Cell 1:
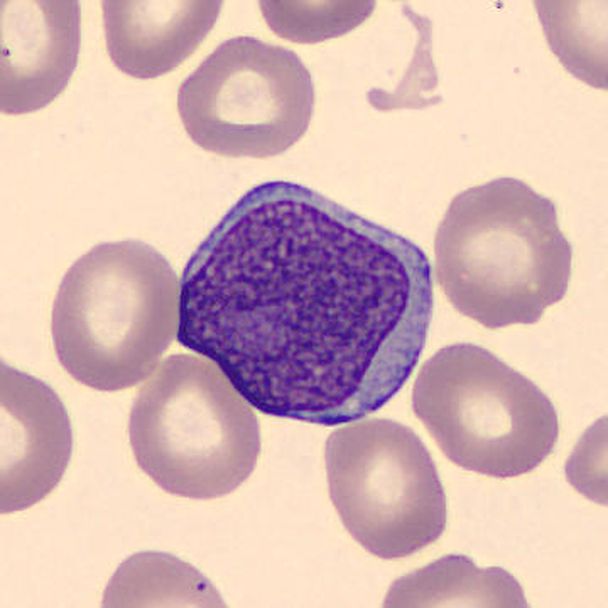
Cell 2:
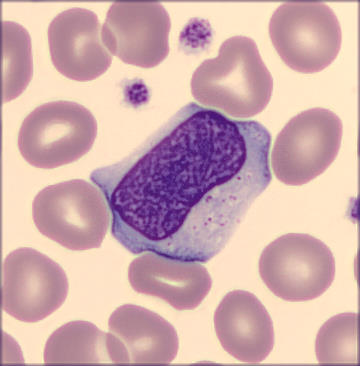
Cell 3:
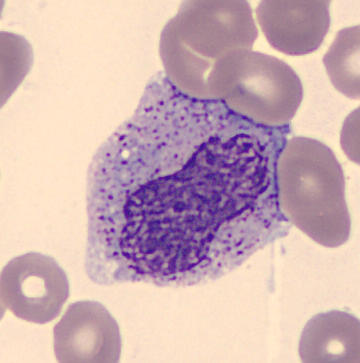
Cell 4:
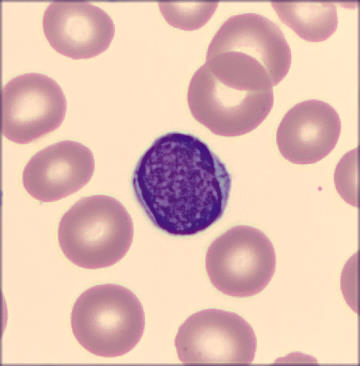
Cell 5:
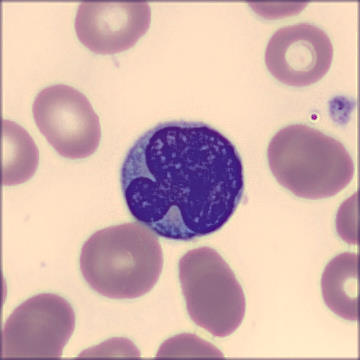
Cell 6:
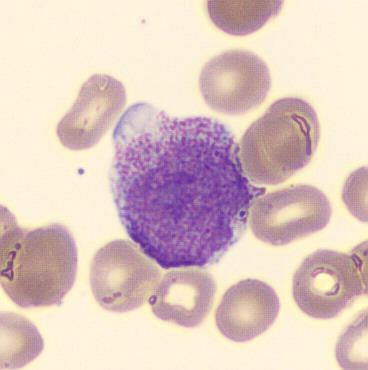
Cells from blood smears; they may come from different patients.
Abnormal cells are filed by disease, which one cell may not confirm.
Cell 1: myeloblast
Cell 2: large granular lymphocyte
Cell 3: metamyelocyte
Cell 4: chronic lymphocytic leukemia cell
Cell 5: undifferentiated blast
Cell 6: acute promyelocytic leukemia (AML-M3) cell